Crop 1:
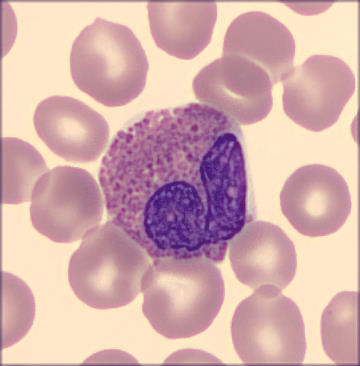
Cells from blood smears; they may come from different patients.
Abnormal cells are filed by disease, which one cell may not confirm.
Eosinophil.
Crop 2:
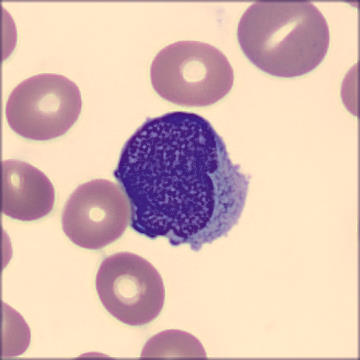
Acute promyelocytic leukemia (AML-M3) cell.